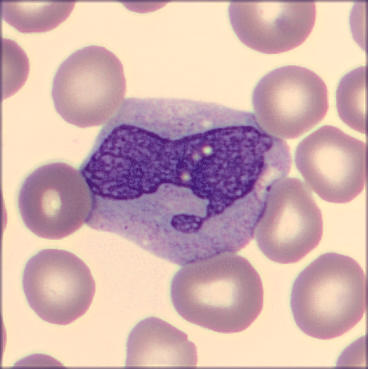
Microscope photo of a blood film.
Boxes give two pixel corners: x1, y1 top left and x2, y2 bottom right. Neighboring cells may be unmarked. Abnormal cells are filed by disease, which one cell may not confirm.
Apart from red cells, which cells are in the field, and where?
Monocyte: x1=76 y1=94 x2=289 y2=265